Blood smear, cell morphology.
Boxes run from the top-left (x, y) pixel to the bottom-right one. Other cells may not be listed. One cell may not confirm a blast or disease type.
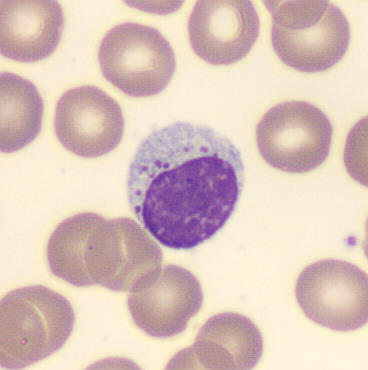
Large granular lymphocyte: (125, 118) to (247, 252)